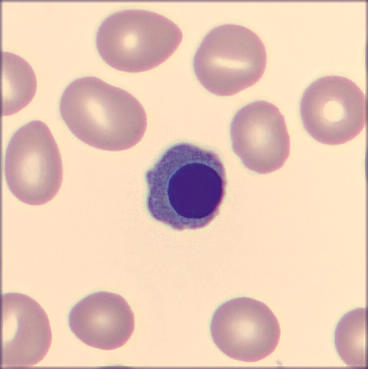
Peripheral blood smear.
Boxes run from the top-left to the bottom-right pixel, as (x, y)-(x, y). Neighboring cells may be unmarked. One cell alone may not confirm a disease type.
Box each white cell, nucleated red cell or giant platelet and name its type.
Erythroblast: (143, 141)-(228, 231)